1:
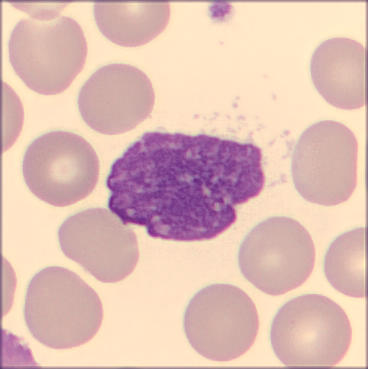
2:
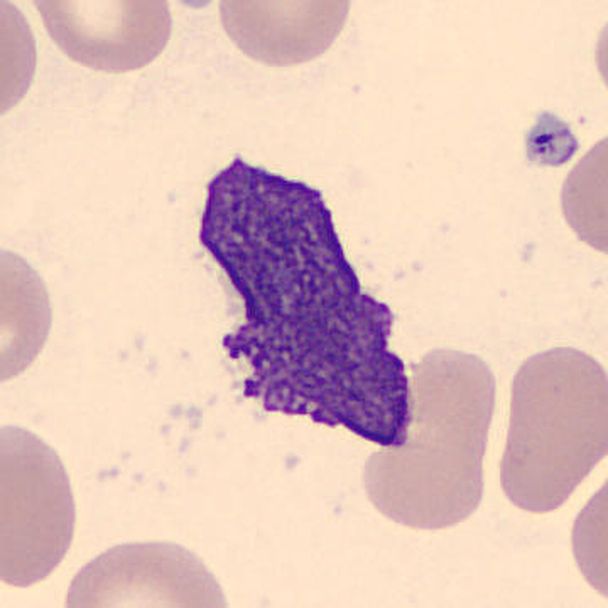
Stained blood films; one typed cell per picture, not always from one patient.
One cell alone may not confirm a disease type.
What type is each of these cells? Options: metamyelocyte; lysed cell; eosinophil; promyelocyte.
1: lysed cell
2: lysed cell